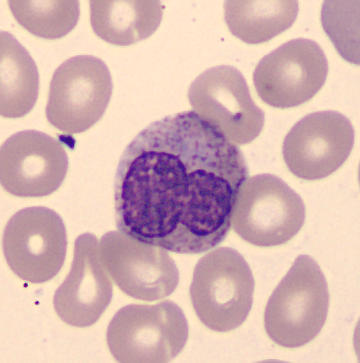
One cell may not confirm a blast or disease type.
Blood smear, cell morphology.
Metamyelocyte.